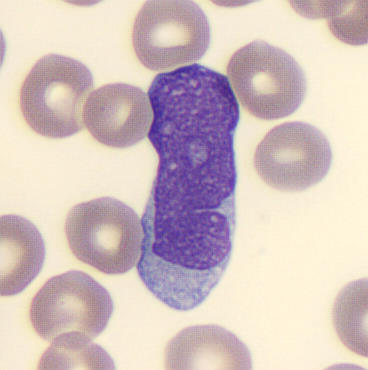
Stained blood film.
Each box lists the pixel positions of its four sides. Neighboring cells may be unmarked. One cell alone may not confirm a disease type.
Myeloblast: left=135, top=58, right=241, bottom=318